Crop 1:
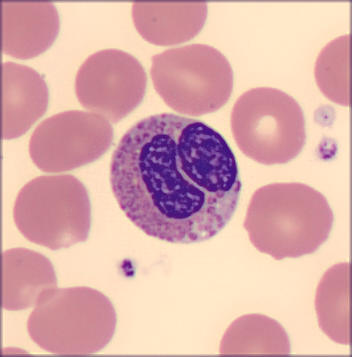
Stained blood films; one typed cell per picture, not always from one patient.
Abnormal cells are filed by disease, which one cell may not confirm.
Eosinophil.
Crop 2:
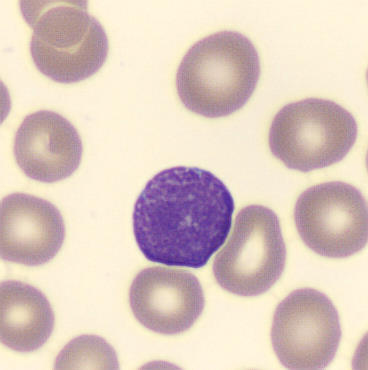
Undifferentiated blast.
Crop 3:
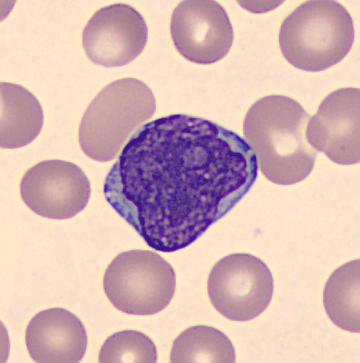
Lymphoblast.